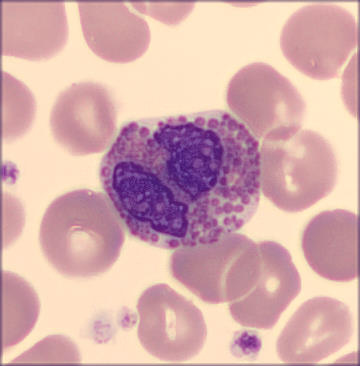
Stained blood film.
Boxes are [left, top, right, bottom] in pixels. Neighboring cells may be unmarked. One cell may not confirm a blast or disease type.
[99, 107, 259, 249]: eosinophil